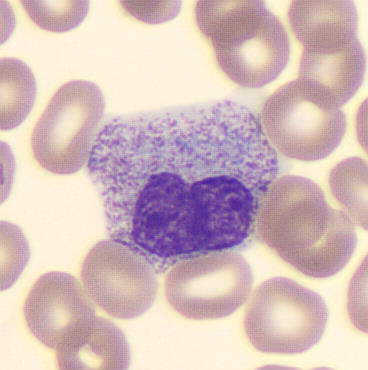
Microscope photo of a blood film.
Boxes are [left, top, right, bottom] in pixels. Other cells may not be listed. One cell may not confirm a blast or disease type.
Metamyelocyte: [85, 97, 276, 277]